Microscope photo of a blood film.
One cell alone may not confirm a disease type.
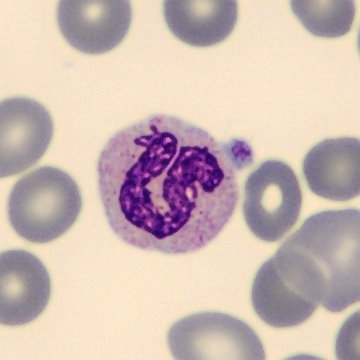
This is a neutrophil.